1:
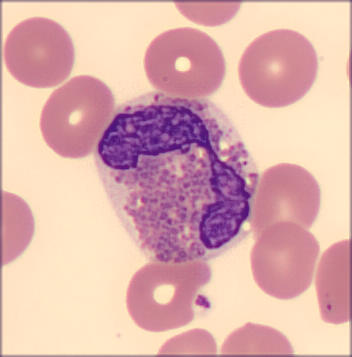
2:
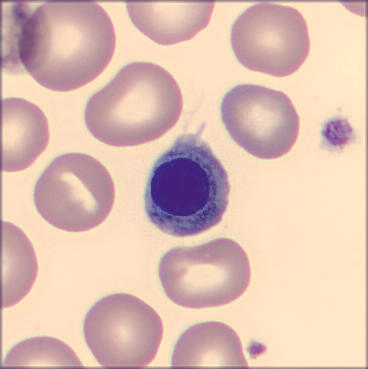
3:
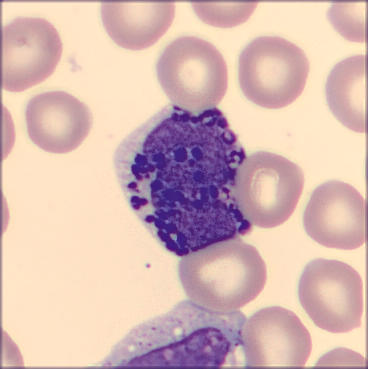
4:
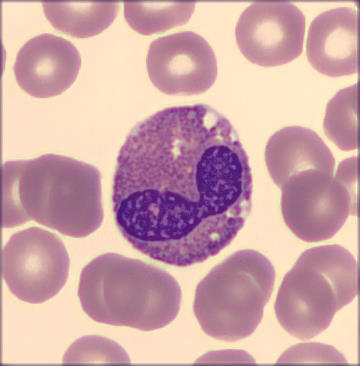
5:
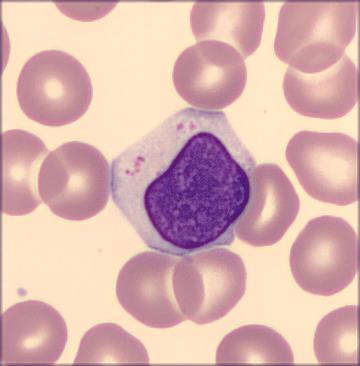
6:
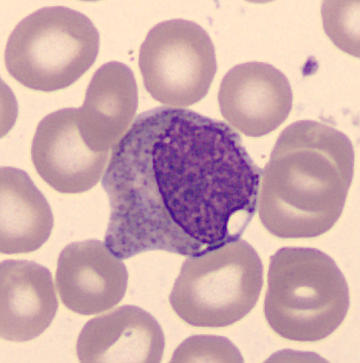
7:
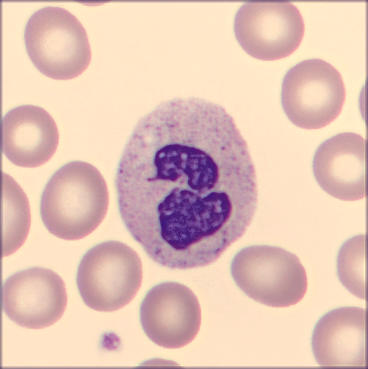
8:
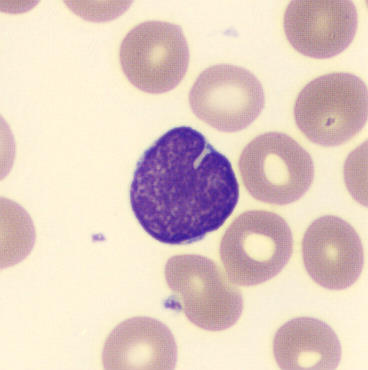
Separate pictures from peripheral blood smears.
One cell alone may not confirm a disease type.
1: eosinophil
2: erythroblast
3: basophil
4: eosinophil
5: large granular lymphocyte
6: myelocyte
7: neutrophil
8: mantle cell lymphoma cell